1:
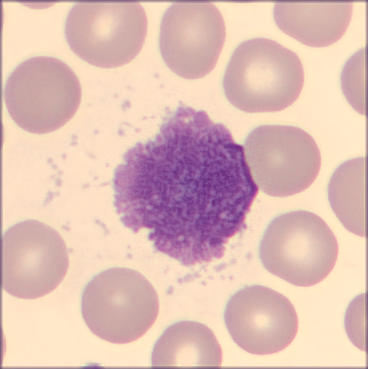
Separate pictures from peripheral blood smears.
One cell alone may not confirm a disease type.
Lysed cell.
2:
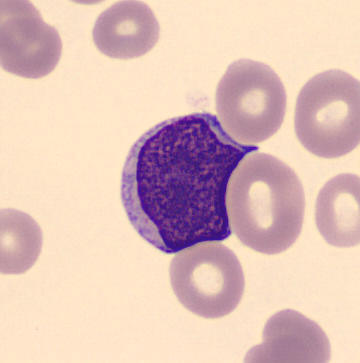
Lymphoblast.
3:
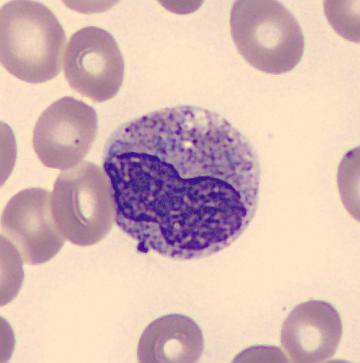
Metamyelocyte.
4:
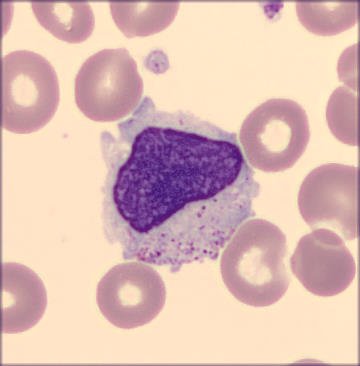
Large granular lymphocyte.
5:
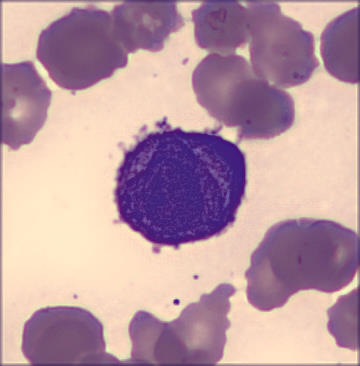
Acute promyelocytic leukemia (AML-M3) cell.
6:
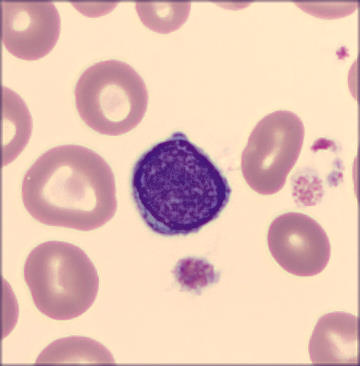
Chronic lymphocytic leukemia cell.
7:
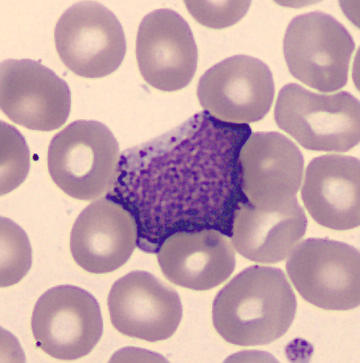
Myelocyte.
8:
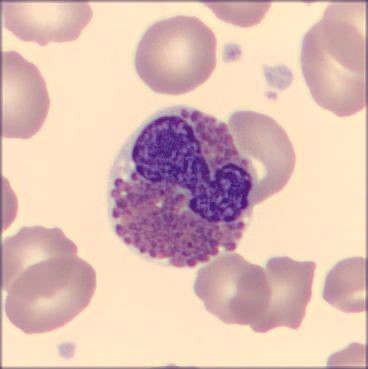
Eosinophil.